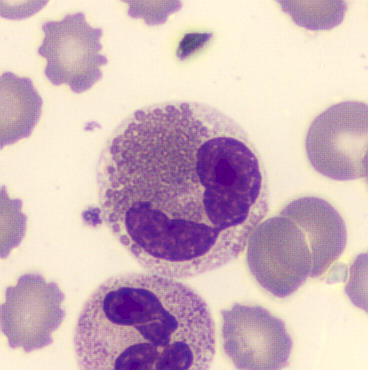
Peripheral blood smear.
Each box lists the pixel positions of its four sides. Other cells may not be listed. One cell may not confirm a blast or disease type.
Eosinophil: left=93, top=98, right=268, bottom=279